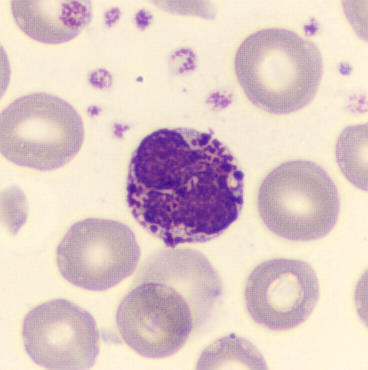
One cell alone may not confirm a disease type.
Blood smear, cell morphology.
Classified as a basophil.